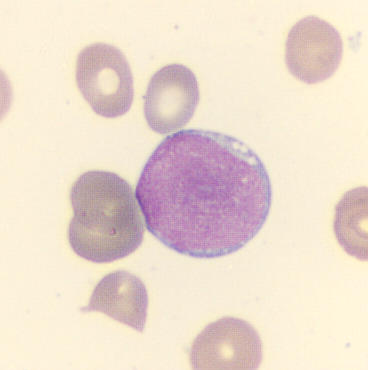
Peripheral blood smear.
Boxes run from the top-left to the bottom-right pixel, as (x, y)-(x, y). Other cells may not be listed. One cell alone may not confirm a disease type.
Lymphoblast: (132, 125)-(275, 261)